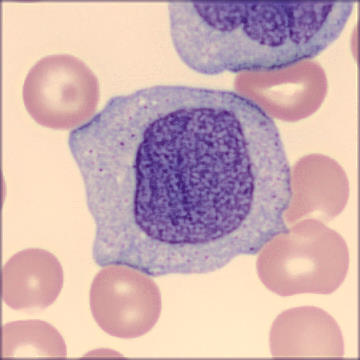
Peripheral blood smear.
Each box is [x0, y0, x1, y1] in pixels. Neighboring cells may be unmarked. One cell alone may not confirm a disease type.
Monoblast: [74, 81, 290, 279]